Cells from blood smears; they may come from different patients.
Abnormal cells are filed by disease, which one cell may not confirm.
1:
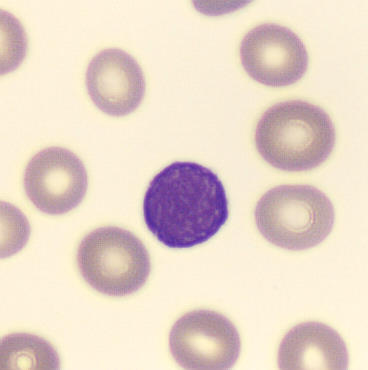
Follicular lymphoma cell.
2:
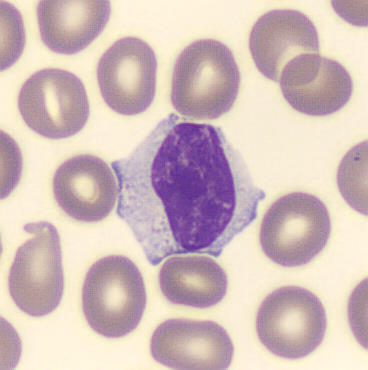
Large granular lymphocyte.
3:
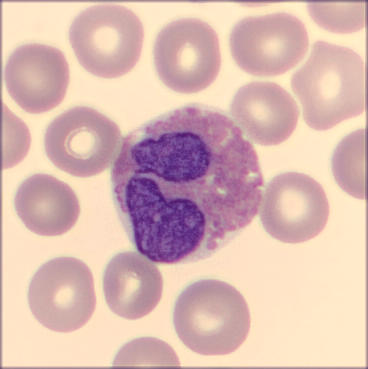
Eosinophil.
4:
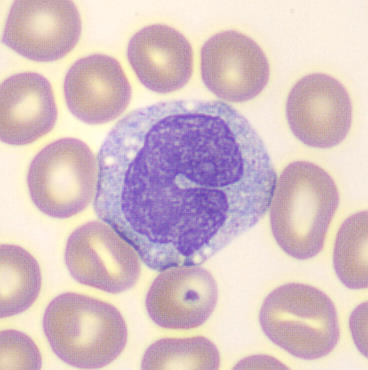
Monocyte.
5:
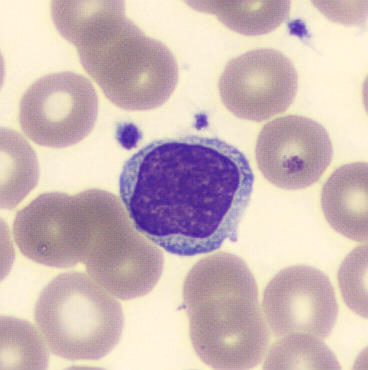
Hyperbasophilic/activated lymphocyte.
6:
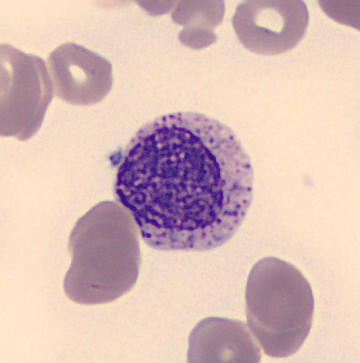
Myelocyte.